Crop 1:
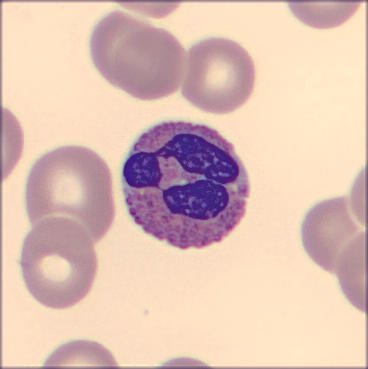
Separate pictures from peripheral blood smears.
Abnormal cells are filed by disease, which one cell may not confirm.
Eosinophil.
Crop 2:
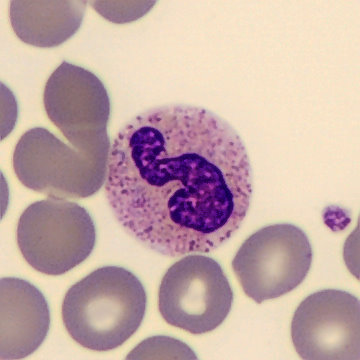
Neutrophil.
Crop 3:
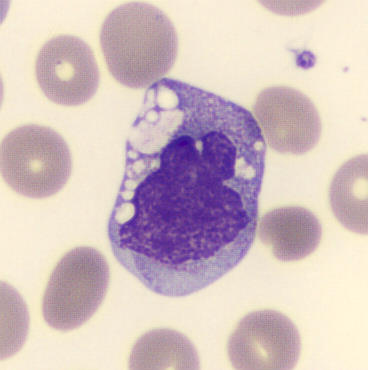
Monocyte.
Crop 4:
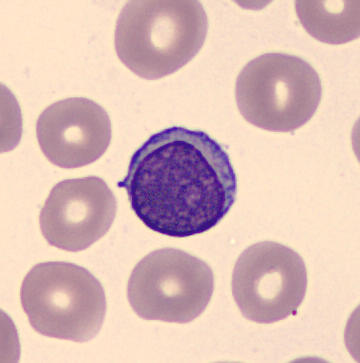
Chronic lymphocytic leukemia cell.
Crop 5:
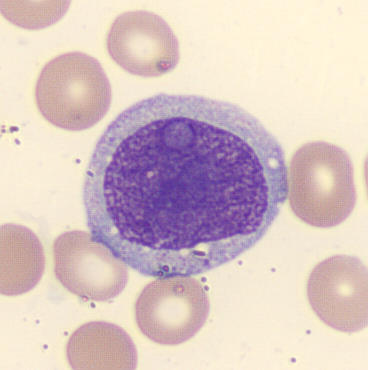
Monoblast.
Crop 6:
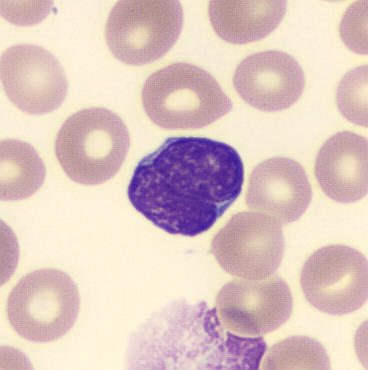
Mantle cell lymphoma cell.